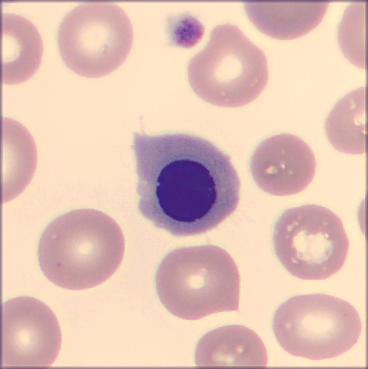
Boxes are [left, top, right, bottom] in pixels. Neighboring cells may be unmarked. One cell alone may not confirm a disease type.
Peripheral blood smear.
[133, 132, 240, 238]: erythroblast